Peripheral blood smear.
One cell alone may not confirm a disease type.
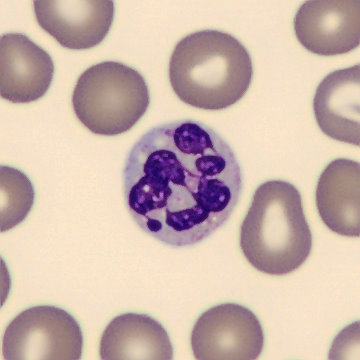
Classified as a neutrophil.